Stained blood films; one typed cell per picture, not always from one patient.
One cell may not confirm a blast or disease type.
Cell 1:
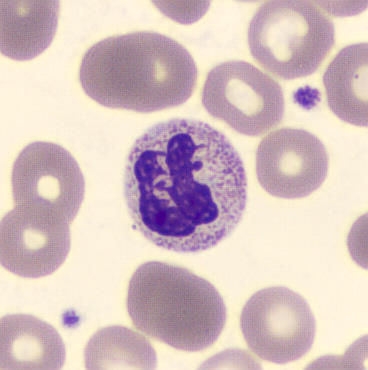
Neutrophil.
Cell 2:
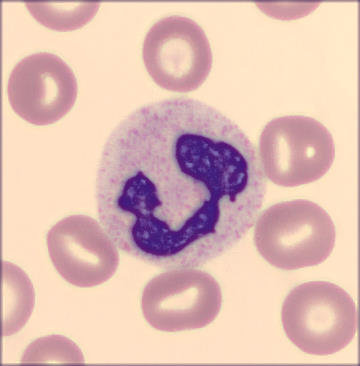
Neutrophil.
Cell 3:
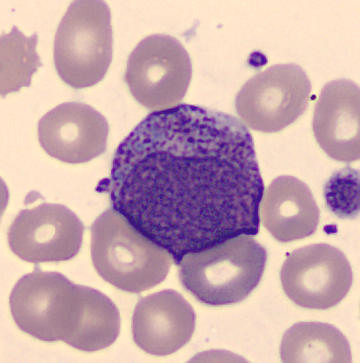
Promyelocyte.
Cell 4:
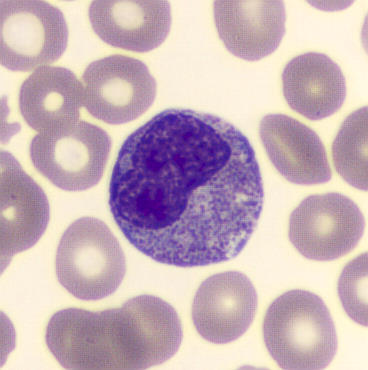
Metamyelocyte.
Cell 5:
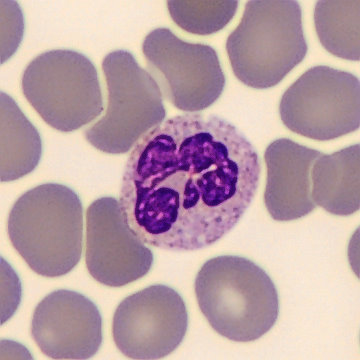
Neutrophil.
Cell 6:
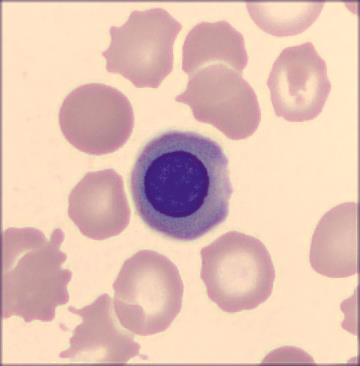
Erythroblast.
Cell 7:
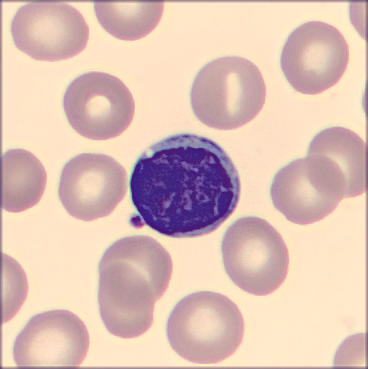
Chronic lymphocytic leukemia cell.
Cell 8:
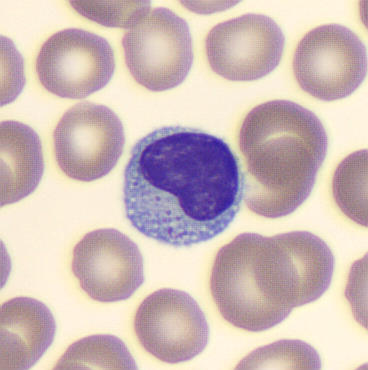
Large granular lymphocyte.